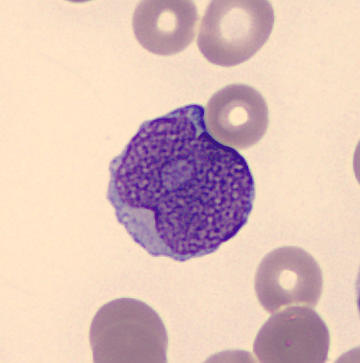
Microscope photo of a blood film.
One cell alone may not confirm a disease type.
Classified as a myeloblast.